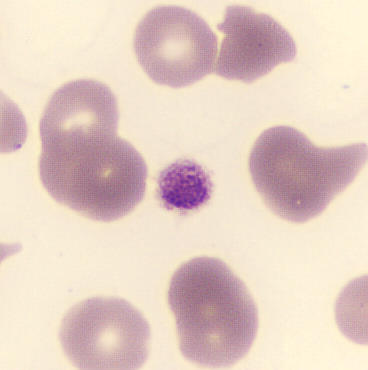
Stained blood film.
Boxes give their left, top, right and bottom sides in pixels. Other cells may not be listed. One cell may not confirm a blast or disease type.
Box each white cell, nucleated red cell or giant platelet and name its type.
Giant platelet: left=130, top=145, right=227, bottom=215